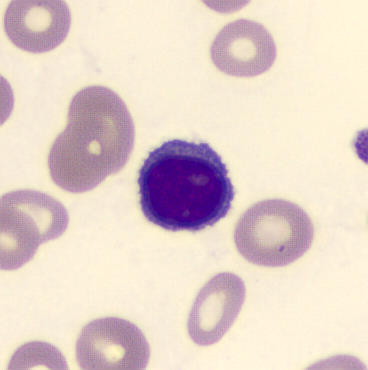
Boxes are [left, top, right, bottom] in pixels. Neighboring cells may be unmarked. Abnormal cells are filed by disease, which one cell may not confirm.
Blood smear, cell morphology.
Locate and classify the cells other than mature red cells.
Lymphocyte: [135, 135, 235, 233]